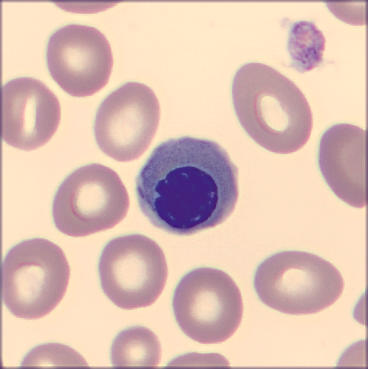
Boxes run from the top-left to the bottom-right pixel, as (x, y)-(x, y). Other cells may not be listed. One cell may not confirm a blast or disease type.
Microscope photo of a blood film.
(135, 134)-(238, 235): erythroblast